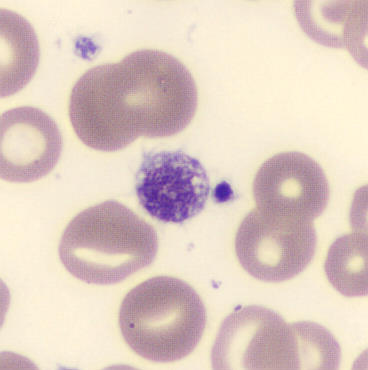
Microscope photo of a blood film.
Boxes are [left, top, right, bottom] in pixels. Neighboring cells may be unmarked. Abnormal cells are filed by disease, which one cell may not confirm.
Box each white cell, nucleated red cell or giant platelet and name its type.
Giant platelet: [132, 147, 212, 223]